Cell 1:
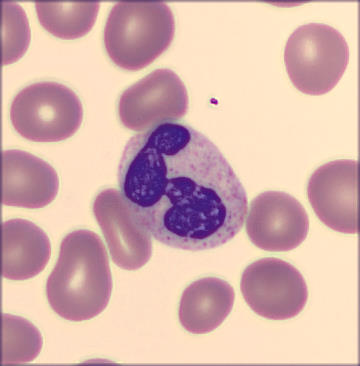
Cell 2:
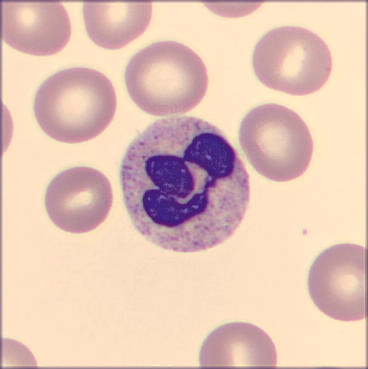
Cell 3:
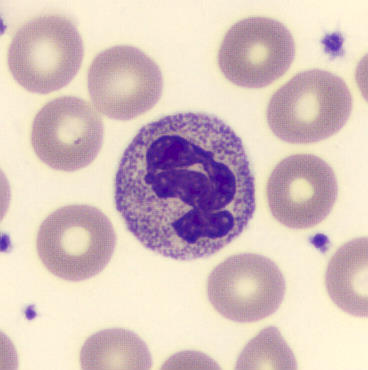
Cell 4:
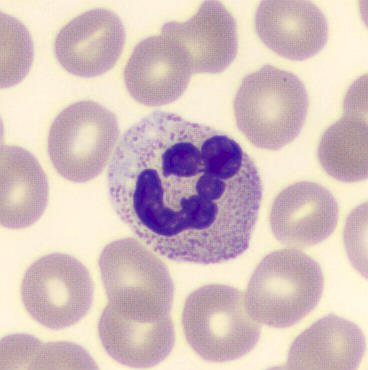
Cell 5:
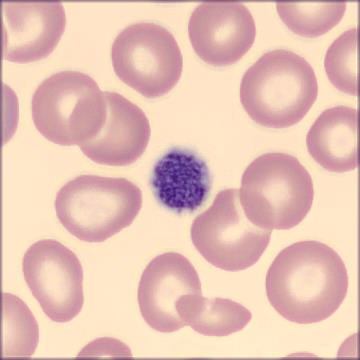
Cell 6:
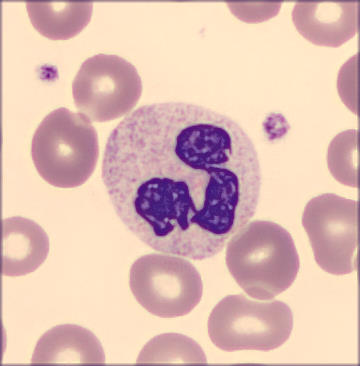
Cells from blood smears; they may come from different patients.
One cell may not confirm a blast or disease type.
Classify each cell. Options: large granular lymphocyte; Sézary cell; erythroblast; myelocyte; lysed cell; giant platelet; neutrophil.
Cell 1: neutrophil
Cell 2: neutrophil
Cell 3: neutrophil
Cell 4: neutrophil
Cell 5: giant platelet
Cell 6: neutrophil